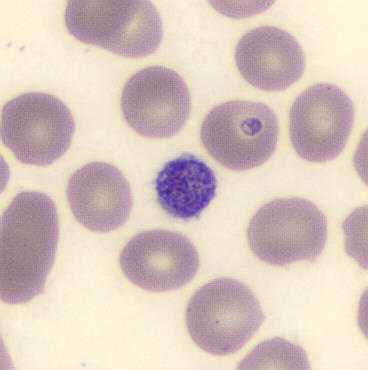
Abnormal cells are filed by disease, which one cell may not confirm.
Blood smear, cell morphology.
Giant platelet.